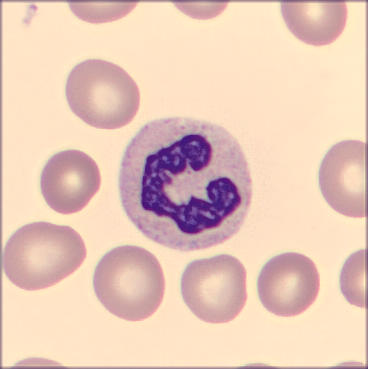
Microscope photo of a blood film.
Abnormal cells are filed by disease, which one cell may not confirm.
Neutrophil.